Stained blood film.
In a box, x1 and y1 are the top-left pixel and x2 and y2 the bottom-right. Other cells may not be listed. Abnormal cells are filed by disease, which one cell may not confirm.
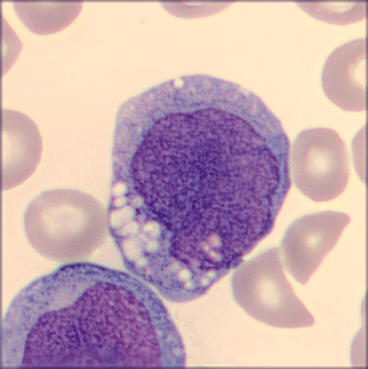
x1=8 y1=249 x2=180 y2=369: monoblast
x1=107 y1=69 x2=289 y2=302: monoblast